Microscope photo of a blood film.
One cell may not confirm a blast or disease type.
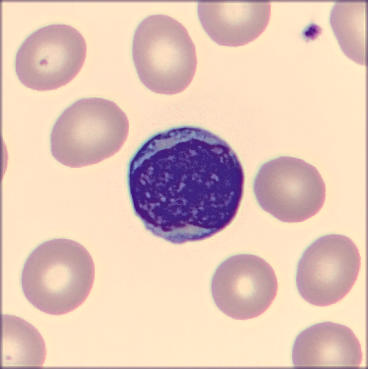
Chronic lymphocytic leukemia cell.